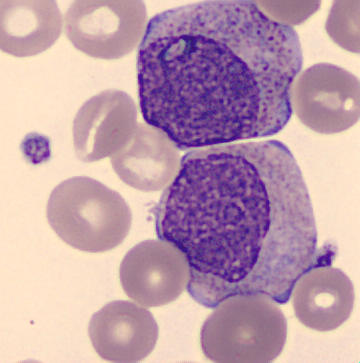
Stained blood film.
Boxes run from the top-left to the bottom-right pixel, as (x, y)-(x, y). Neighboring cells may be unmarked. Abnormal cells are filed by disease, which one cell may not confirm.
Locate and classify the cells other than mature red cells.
Myelocyte: (133, 0)-(300, 152)
Myelocyte: (153, 139)-(318, 308)